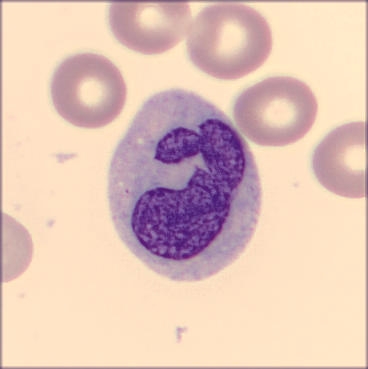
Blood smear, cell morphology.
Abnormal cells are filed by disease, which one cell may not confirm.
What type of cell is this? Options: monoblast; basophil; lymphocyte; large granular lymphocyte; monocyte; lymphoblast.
Monocyte.